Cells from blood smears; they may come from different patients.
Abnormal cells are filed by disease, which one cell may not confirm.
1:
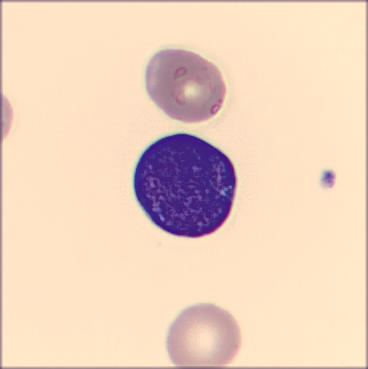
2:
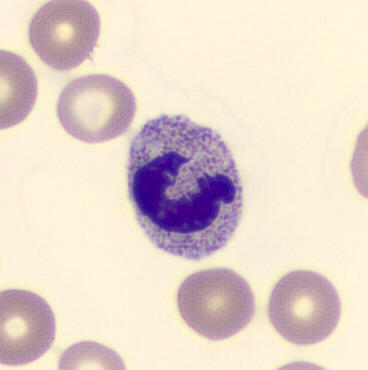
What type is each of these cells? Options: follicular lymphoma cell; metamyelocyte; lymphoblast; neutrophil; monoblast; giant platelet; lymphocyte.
1: lymphoblast
2: neutrophil